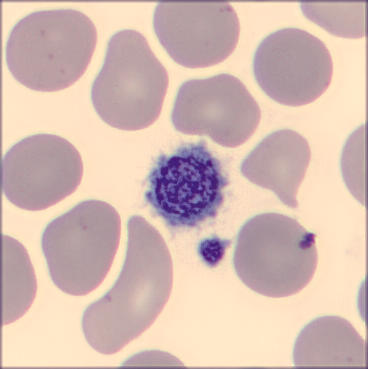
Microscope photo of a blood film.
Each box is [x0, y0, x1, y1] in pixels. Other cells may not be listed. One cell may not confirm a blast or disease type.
Giant platelet: [140, 140, 229, 229]